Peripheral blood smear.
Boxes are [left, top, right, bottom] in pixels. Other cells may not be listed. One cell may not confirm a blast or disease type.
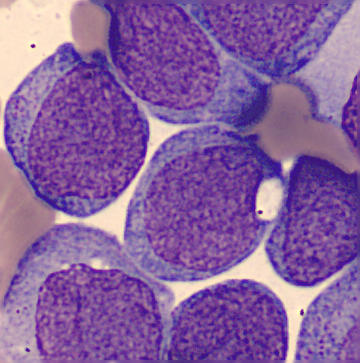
Monoblast: [1, 42, 152, 221]
Monoblast: [4, 245, 151, 363]
Monoblast: [71, 11, 256, 148]
Monoblast: [111, 128, 283, 268]
Monoblast: [267, 141, 352, 271]
5 cells are marked: monoblast (5).